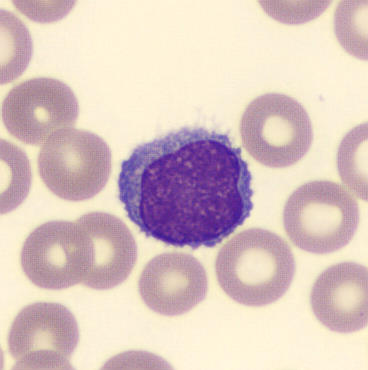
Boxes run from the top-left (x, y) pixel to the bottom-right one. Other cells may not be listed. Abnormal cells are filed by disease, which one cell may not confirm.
Peripheral blood smear.
(116, 123) to (256, 251): lymphocyte